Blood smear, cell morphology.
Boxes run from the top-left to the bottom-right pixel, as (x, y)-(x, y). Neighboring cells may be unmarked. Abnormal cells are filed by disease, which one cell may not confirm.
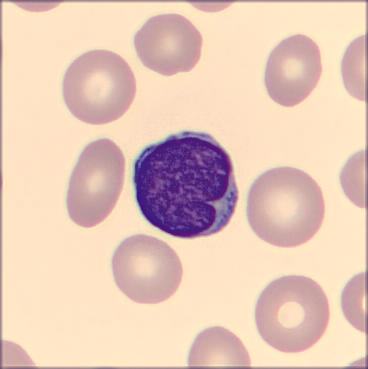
(131, 127)-(239, 239): lymphocyte